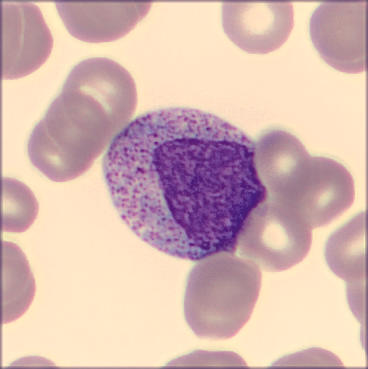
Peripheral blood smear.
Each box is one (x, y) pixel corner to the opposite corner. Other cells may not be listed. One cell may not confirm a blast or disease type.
Myelocyte: (101, 103) to (265, 261)